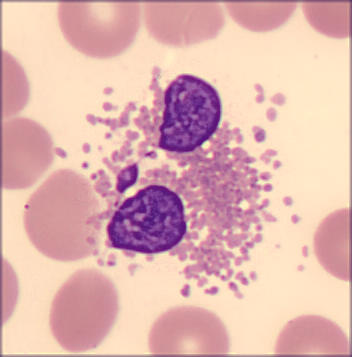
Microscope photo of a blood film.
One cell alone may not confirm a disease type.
Classified as an eosinophil.